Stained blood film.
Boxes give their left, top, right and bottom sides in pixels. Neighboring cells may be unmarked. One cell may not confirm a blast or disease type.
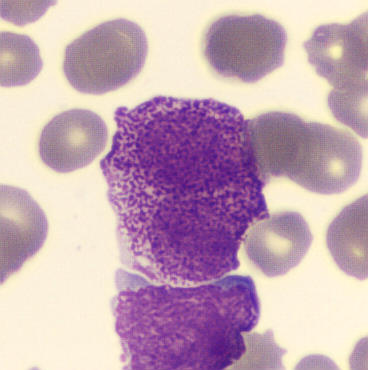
Acute promyelocytic leukemia (AML-M3) cell: left=98, top=91, right=265, bottom=287